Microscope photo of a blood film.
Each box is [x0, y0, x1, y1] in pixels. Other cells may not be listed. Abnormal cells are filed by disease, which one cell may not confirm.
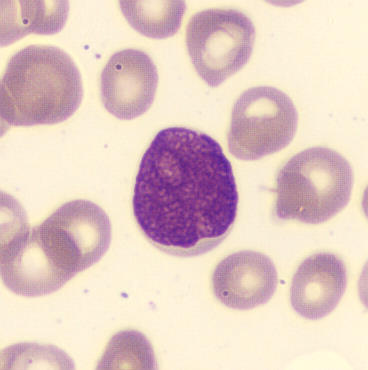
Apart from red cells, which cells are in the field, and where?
Lymphoblast: [129, 122, 241, 259]